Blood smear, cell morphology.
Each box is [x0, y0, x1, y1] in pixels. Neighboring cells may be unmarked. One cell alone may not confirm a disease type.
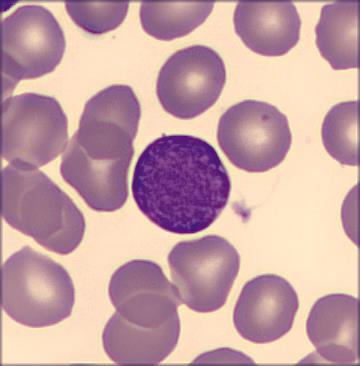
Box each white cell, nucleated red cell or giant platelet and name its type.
Follicular lymphoma cell: [130, 132, 230, 236]